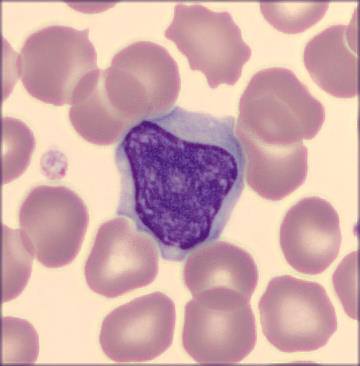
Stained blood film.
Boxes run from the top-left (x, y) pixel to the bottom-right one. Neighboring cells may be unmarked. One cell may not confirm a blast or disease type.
(114, 106) to (245, 262): hyperbasophilic/activated lymphocyte